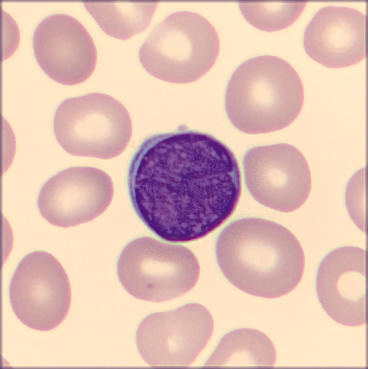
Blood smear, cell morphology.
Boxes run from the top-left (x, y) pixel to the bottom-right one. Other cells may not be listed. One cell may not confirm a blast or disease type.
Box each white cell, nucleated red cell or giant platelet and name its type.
Sézary cell: (127, 126) to (241, 243)